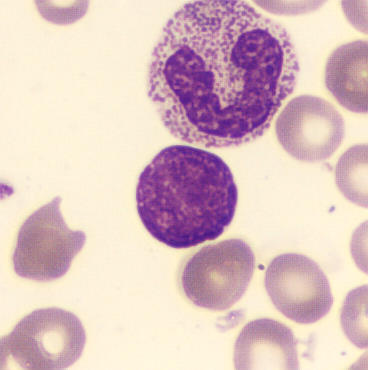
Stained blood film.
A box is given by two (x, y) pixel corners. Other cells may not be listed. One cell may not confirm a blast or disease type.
Lymphoblast: (133, 142)-(240, 250)
Neutrophil: (145, 1)-(300, 151)